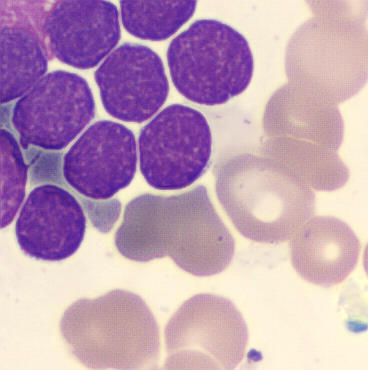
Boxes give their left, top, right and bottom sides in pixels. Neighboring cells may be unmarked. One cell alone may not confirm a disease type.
Microscope photo of a blood film.
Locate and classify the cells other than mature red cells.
Follicular lymphoma cell: left=0, top=54, right=71, bottom=117
Follicular lymphoma cell: left=6, top=172, right=93, bottom=259
Follicular lymphoma cell: left=18, top=60, right=83, bottom=135
Follicular lymphoma cell: left=52, top=0, right=110, bottom=62
Follicular lymphoma cell: left=61, top=118, right=122, bottom=190
Follicular lymphoma cell: left=105, top=31, right=158, bottom=101
Follicular lymphoma cell: left=136, top=102, right=247, bottom=192
Follicular lymphoma cell: left=166, top=3, right=251, bottom=107
8 cells are marked: follicular lymphoma cell (8).